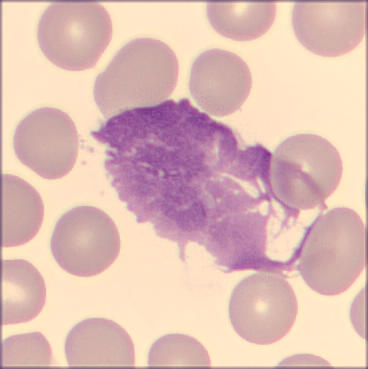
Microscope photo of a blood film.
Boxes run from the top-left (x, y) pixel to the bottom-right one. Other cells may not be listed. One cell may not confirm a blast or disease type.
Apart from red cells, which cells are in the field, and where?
Lysed cell: (92, 98) to (284, 270)